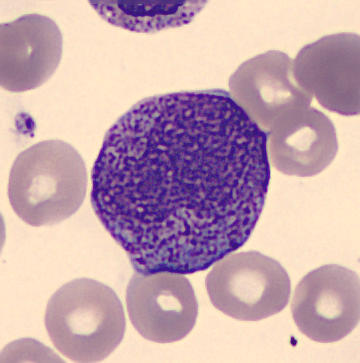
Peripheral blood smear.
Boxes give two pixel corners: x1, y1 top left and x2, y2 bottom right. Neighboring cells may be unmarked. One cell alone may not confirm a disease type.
Promyelocyte: x1=88 y1=86 x2=266 y2=278